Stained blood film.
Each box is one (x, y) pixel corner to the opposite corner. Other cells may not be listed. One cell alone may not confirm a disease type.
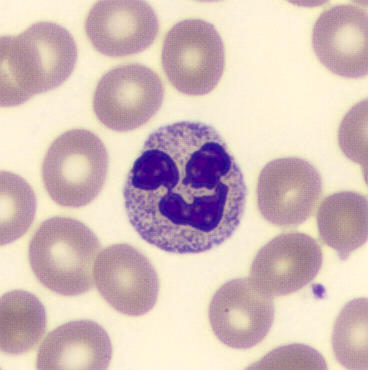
(121, 119) to (249, 256): neutrophil